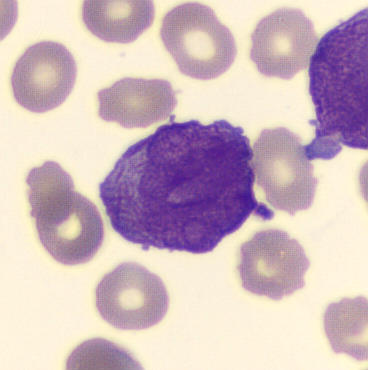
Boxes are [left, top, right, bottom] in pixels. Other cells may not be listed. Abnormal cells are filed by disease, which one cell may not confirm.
Microscope photo of a blood film.
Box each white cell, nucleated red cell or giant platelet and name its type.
Acute promyelocytic leukemia (AML-M3) cell: [98, 116, 258, 258]
Acute promyelocytic leukemia (AML-M3) cell: [282, 0, 368, 185]